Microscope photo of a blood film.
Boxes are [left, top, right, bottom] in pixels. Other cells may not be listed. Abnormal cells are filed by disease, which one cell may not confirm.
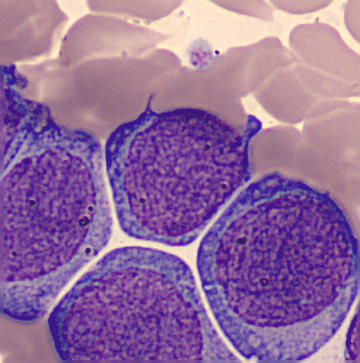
[100, 99, 254, 270]: monoblast
[194, 168, 357, 362]: monoblast